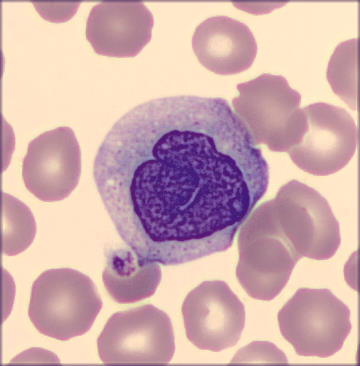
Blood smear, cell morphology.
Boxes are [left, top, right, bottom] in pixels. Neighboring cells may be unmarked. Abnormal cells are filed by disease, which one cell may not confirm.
[93, 93, 266, 267]: monocyte